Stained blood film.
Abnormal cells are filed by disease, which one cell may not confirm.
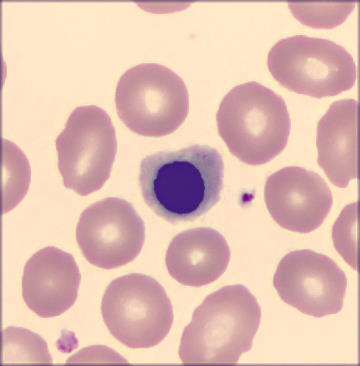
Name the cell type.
This is an erythroblast.